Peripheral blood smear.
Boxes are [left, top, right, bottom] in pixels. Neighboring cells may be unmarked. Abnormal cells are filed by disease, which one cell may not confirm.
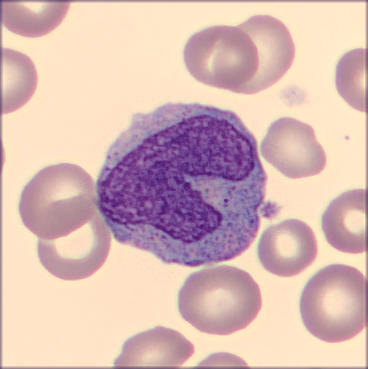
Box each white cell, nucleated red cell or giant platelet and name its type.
Monocyte: [95, 99, 267, 270]